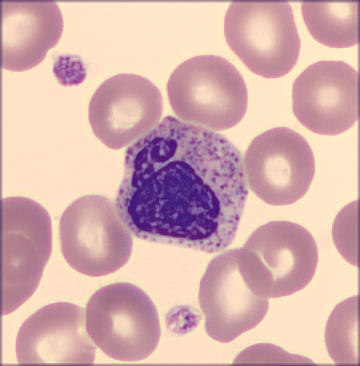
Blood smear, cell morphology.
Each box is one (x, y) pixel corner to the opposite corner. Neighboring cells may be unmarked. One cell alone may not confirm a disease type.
Neutrophil: (115, 117) to (249, 255)